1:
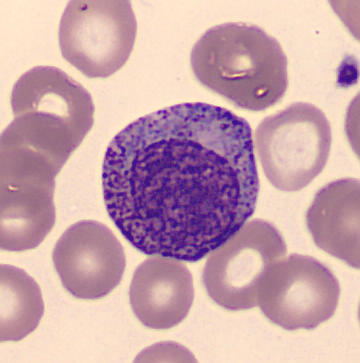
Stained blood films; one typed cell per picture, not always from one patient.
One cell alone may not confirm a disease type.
Promyelocyte.
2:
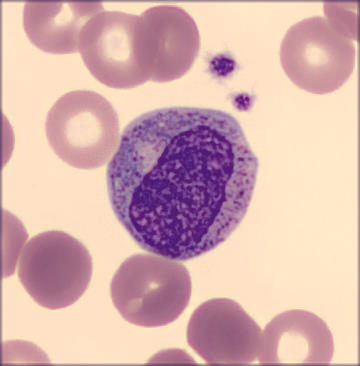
Myelocyte.